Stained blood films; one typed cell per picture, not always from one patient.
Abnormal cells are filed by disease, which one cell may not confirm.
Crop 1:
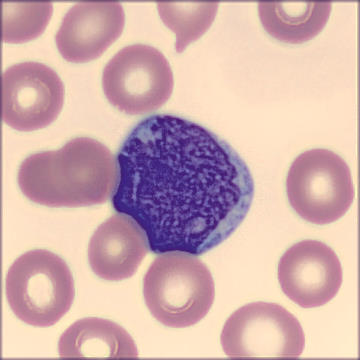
Undifferentiated blast.
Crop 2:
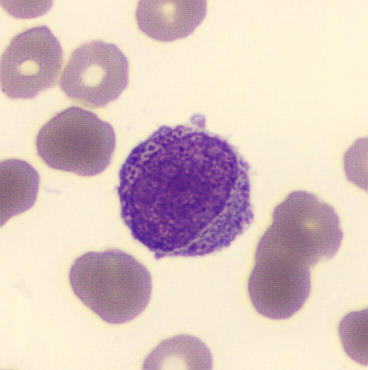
Acute promyelocytic leukemia (AML-M3) cell.
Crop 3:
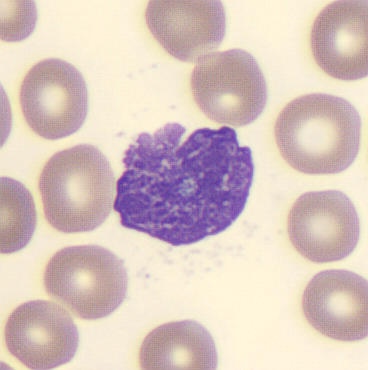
Lysed cell.
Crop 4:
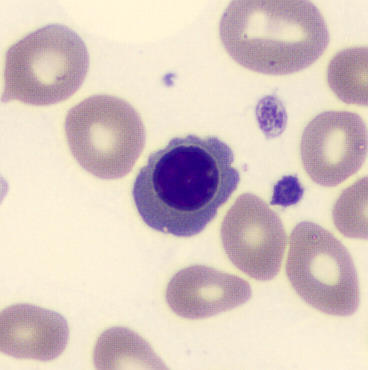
Erythroblast.
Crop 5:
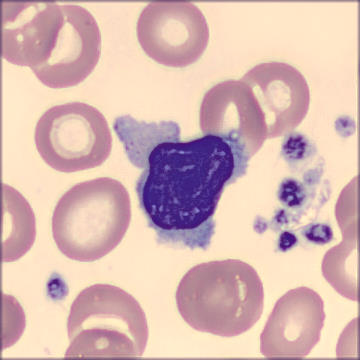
Large granular lymphocyte.
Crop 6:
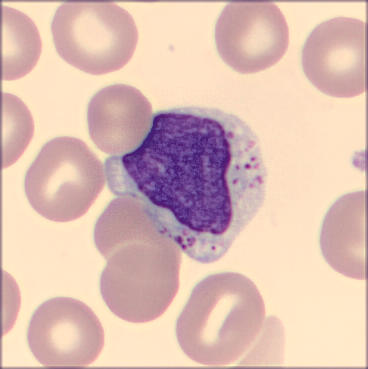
Large granular lymphocyte.